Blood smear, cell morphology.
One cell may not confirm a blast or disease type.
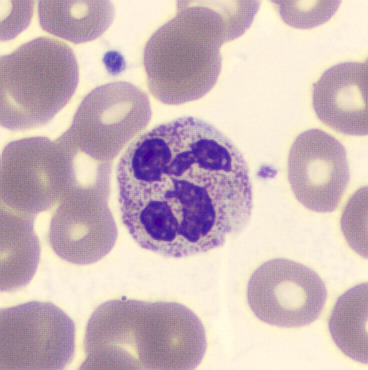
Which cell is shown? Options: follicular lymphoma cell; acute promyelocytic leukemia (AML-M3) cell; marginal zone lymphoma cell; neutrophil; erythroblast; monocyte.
Neutrophil.